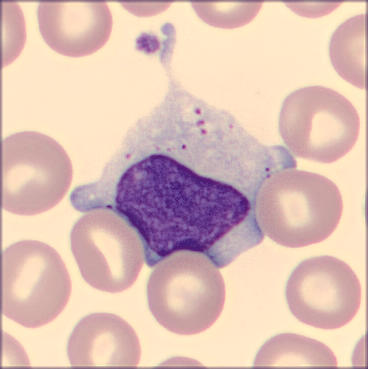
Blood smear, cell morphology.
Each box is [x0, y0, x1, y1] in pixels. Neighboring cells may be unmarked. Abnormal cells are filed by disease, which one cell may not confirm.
[100, 88, 275, 274]: large granular lymphocyte